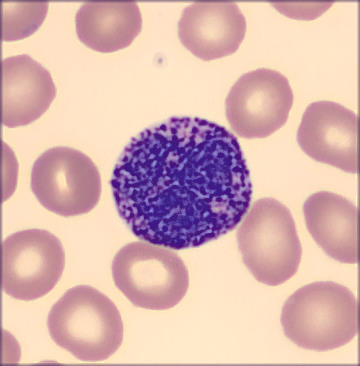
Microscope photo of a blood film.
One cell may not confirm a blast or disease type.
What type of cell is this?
Basophil.